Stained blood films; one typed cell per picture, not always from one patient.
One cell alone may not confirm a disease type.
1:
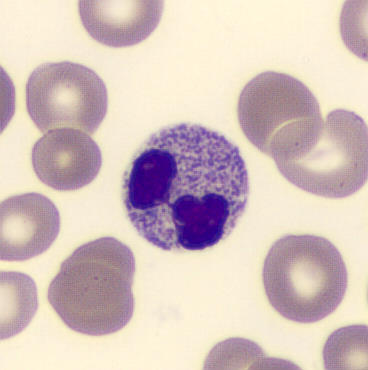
Neutrophil.
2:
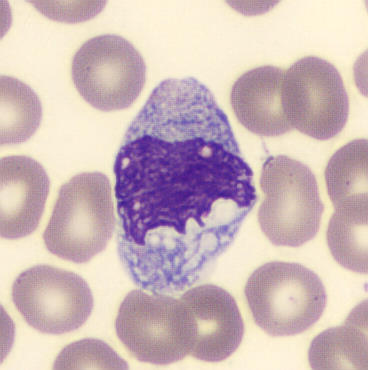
Monocyte.